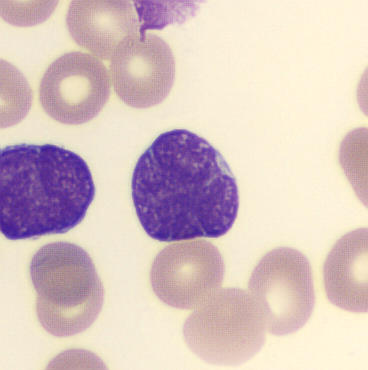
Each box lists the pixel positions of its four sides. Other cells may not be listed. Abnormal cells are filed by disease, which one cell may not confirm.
Peripheral blood smear.
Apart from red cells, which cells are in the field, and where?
Mantle cell lymphoma cell: left=0, top=138, right=98, bottom=241
Mantle cell lymphoma cell: left=128, top=126, right=242, bottom=242